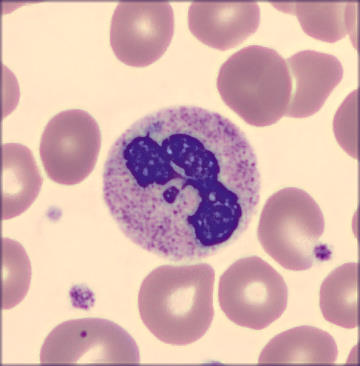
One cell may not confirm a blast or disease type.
Peripheral blood smear.
Cell type: neutrophil.